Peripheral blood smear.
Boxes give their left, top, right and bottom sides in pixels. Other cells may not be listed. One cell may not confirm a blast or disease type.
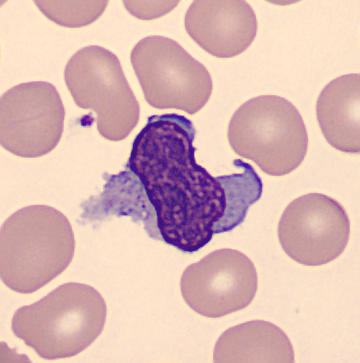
Hyperbasophilic/activated lymphocyte: left=107, top=111, right=260, bottom=254